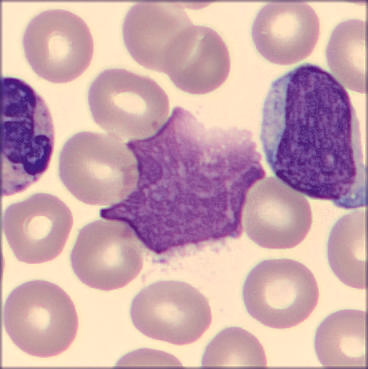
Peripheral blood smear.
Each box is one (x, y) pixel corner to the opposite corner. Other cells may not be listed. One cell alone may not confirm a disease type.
Lysed cell: (100, 111) to (262, 262)
Marginal zone lymphoma cell: (258, 24) to (368, 193)